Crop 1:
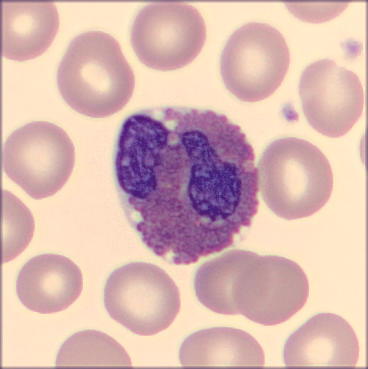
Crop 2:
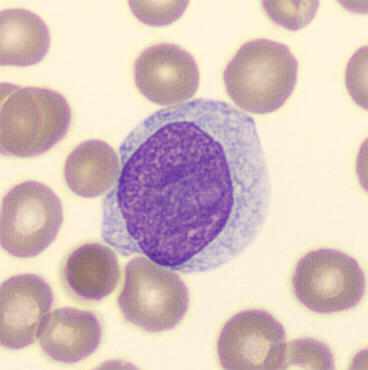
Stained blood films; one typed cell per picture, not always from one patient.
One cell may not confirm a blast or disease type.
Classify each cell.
Crop 1: eosinophil
Crop 2: monoblast